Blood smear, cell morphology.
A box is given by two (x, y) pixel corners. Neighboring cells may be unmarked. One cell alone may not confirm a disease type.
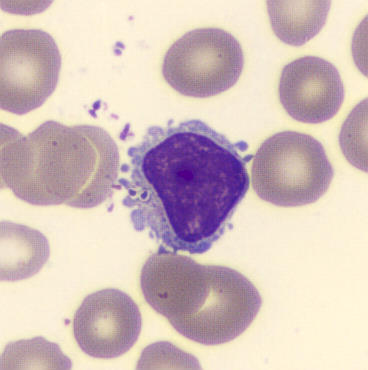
Lymphocyte: (122, 118)-(252, 257)